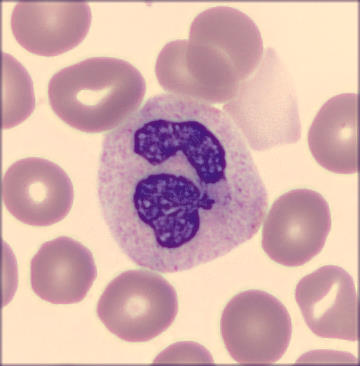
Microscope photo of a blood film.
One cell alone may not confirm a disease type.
The cell is a neutrophil.